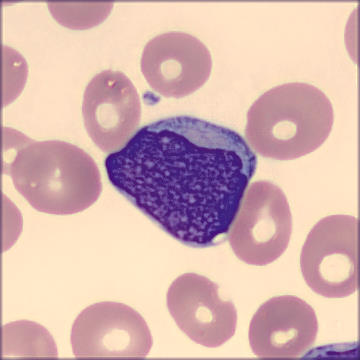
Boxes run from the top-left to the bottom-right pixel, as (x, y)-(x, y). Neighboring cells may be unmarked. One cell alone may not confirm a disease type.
Microscope photo of a blood film.
Undifferentiated blast: (103, 113)-(256, 250)
Undifferentiated blast: (278, 339)-(357, 360)